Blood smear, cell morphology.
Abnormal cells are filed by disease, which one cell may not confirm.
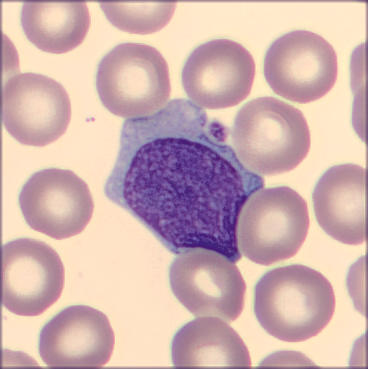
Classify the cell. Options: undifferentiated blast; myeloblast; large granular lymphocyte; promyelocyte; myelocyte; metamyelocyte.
The cell is a myeloblast.